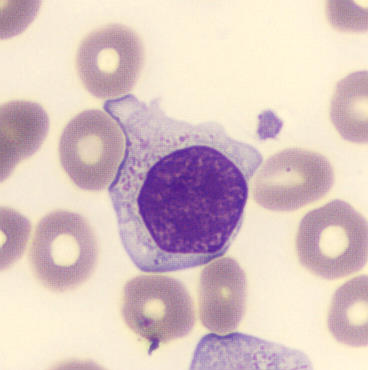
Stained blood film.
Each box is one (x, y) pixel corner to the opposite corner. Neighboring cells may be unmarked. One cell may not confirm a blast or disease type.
(103, 108) to (258, 274): large granular lymphocyte